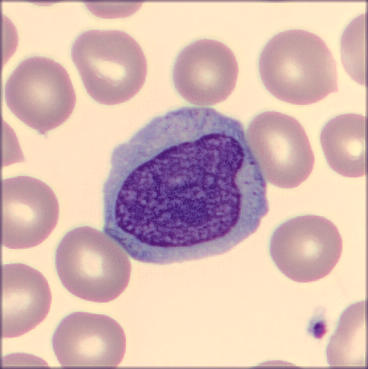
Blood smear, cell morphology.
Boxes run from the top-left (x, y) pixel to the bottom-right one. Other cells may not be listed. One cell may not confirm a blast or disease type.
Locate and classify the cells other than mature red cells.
Hyperbasophilic/activated lymphocyte: (99, 106) to (268, 265)